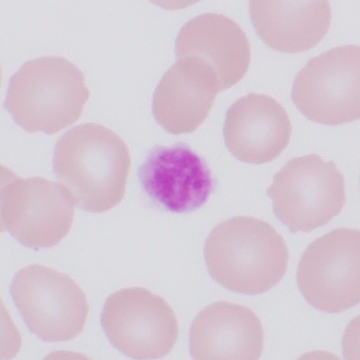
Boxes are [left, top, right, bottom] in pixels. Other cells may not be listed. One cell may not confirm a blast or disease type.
Blood smear, cell morphology.
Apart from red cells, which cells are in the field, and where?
Giant platelet: [134, 140, 216, 214]